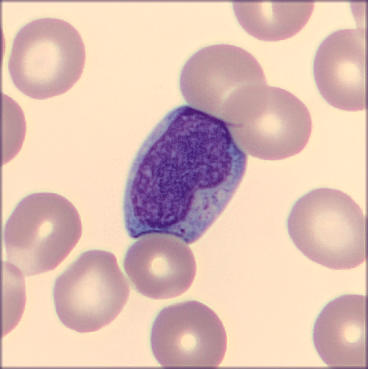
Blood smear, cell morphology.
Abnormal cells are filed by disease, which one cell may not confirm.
The cell is a large granular lymphocyte.